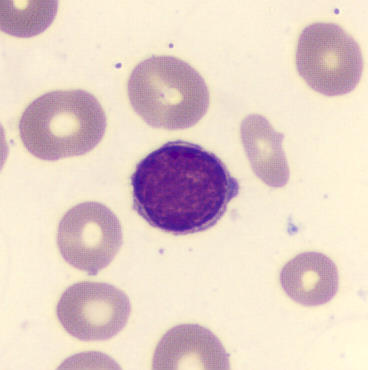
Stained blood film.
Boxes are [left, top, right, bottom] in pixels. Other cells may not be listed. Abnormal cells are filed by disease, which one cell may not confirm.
Lymphocyte: [127, 137, 240, 237]